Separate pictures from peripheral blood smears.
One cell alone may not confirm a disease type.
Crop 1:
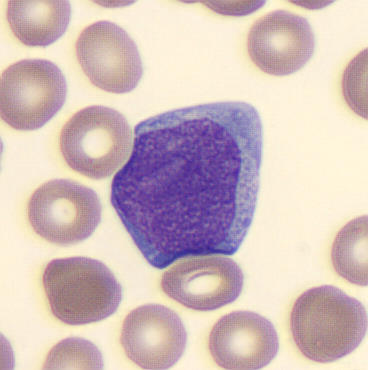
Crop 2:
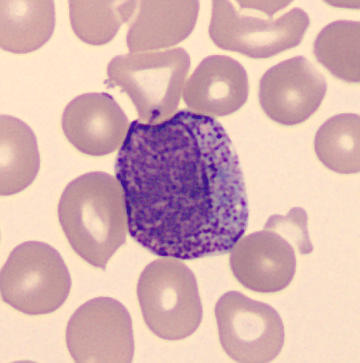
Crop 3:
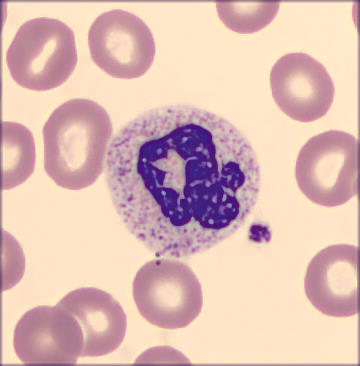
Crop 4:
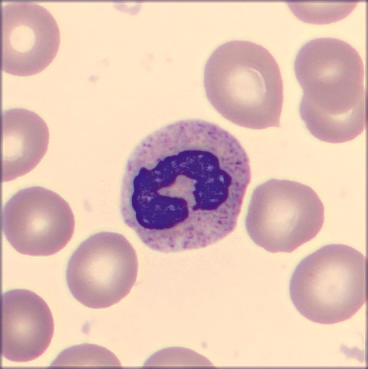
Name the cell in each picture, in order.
Crop 1: myeloblast
Crop 2: promyelocyte
Crop 3: neutrophil
Crop 4: neutrophil